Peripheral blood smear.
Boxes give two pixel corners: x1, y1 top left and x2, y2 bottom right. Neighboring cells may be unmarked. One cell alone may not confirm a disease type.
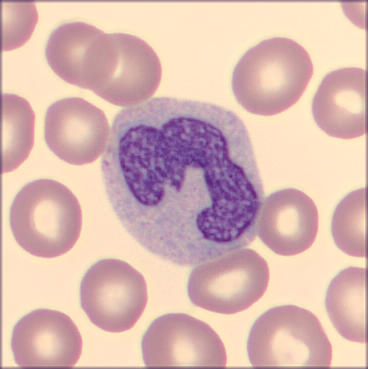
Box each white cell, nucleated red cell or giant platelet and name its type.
Monocyte: x1=100 y1=95 x2=264 y2=268